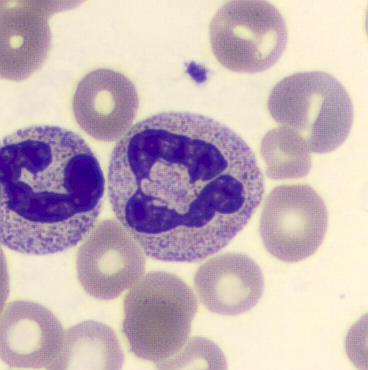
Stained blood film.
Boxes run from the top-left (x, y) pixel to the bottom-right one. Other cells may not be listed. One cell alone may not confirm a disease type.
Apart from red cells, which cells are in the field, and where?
Neutrophil: (0, 122) to (106, 258)
Neutrophil: (105, 109) to (265, 264)